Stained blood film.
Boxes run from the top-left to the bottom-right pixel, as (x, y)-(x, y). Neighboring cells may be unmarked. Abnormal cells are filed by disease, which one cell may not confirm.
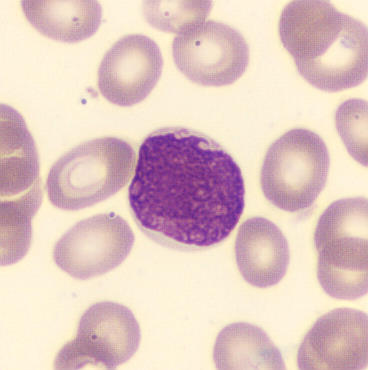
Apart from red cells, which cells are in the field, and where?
Lymphoblast: (126, 122)-(248, 254)